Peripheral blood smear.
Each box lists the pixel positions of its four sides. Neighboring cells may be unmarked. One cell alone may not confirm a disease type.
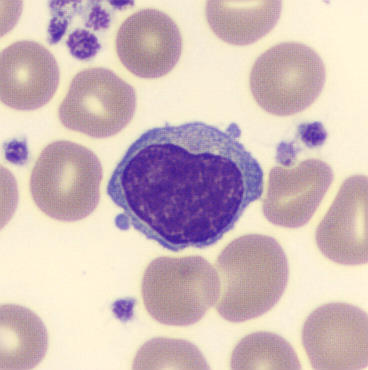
Hyperbasophilic/activated lymphocyte: left=106, top=118, right=264, bottom=252